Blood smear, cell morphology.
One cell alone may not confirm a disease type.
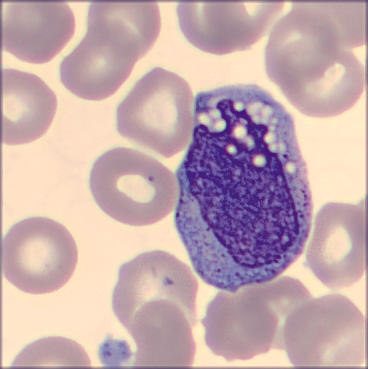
Monocyte.